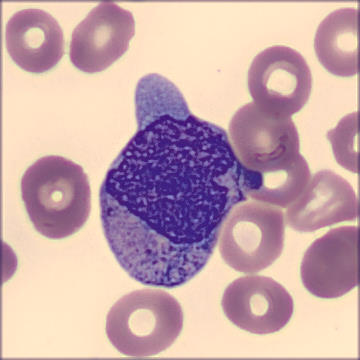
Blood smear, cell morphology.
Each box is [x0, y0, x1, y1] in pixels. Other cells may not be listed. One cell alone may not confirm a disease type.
[96, 81, 244, 293]: acute promyelocytic leukemia (AML-M3) cell